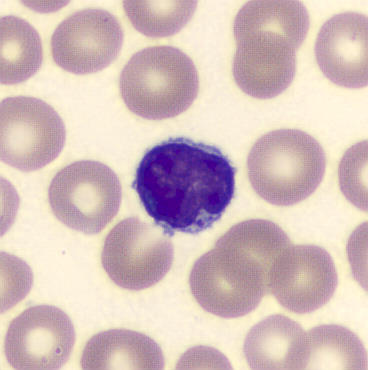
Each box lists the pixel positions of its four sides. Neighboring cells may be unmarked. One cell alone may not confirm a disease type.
Blood smear, cell morphology.
left=131, top=133, right=238, bottom=235: lymphocyte